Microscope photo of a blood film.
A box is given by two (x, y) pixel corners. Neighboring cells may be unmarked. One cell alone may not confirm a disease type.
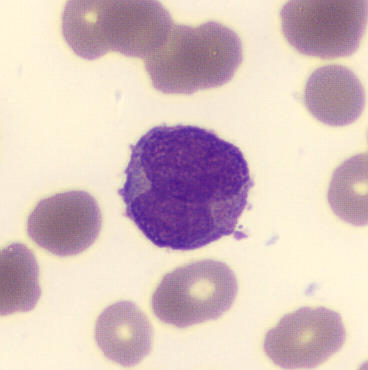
Acute promyelocytic leukemia (AML-M3) cell: (118, 120)-(256, 254)